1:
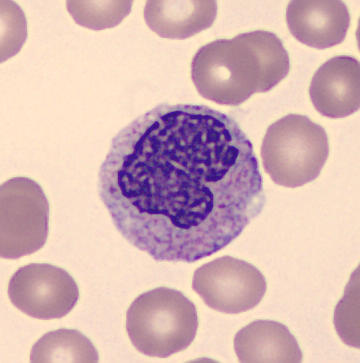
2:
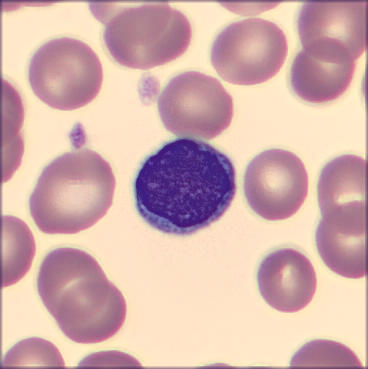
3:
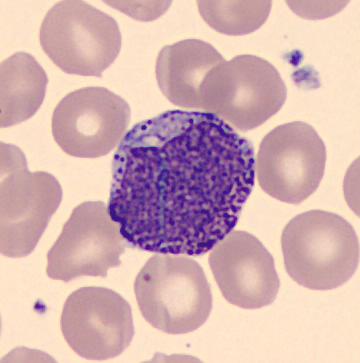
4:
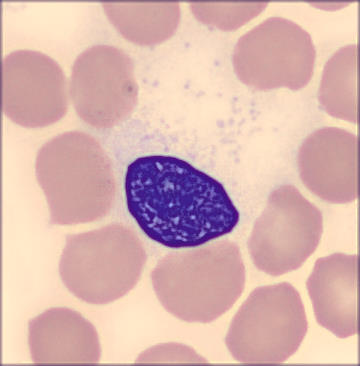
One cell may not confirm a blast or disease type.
Cells from blood smears; they may come from different patients.
1: metamyelocyte
2: lymphocyte
3: promyelocyte
4: lysed cell